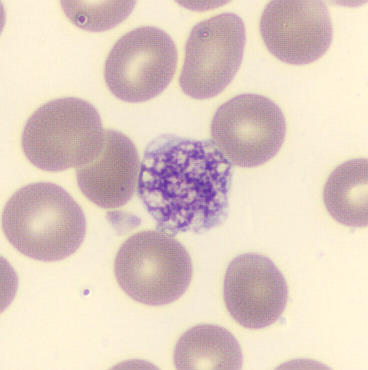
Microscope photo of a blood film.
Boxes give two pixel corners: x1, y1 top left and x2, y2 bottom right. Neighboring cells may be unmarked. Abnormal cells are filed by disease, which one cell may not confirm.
x1=139 y1=132 x2=234 y2=237: giant platelet